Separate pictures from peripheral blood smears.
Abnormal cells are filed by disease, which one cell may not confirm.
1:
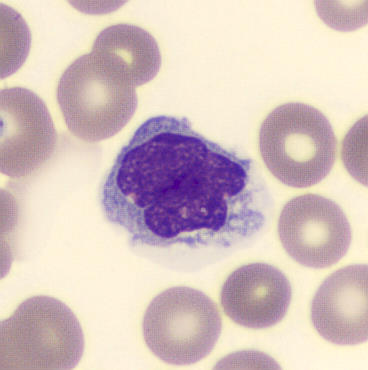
Monocyte.
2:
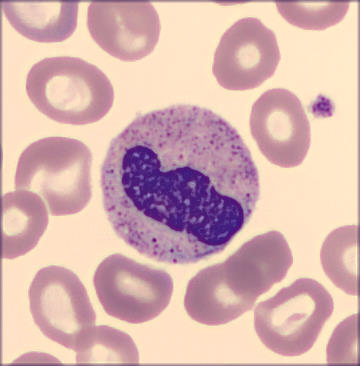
Neutrophil.